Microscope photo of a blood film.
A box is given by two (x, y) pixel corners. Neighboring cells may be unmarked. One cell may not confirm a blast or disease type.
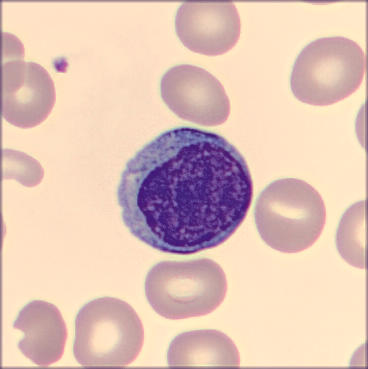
Chronic lymphocytic leukemia cell: (116, 123)-(254, 258)